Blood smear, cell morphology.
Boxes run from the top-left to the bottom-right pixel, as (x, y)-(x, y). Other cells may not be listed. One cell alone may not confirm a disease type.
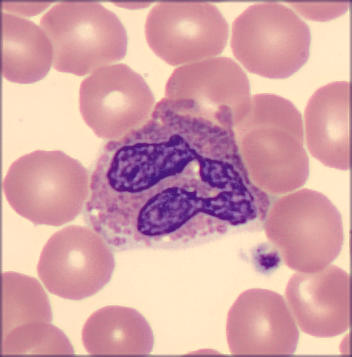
Eosinophil: (86, 99)-(260, 254)